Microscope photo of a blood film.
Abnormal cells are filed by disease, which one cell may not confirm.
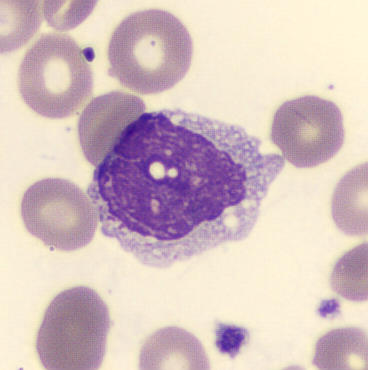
This is a monocyte.